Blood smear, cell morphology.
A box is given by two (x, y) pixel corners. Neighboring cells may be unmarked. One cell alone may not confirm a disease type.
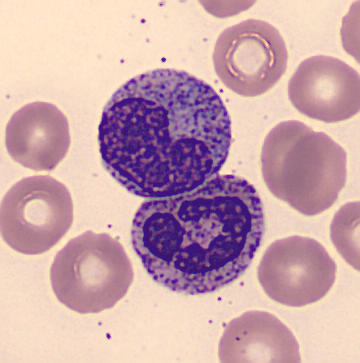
(94, 66)-(234, 202): metamyelocyte